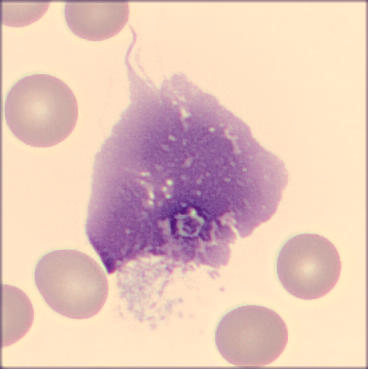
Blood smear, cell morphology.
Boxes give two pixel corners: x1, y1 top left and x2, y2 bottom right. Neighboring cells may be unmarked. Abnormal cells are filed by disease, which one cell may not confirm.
x1=86 y1=76 x2=281 y2=319: lysed cell